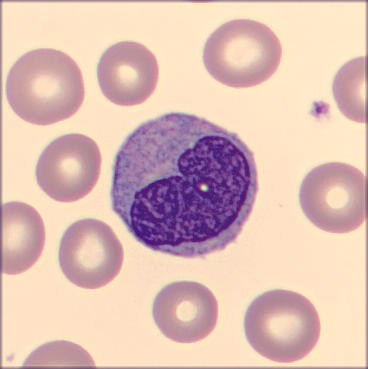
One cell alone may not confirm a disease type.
Microscope photo of a blood film.
Monocyte.